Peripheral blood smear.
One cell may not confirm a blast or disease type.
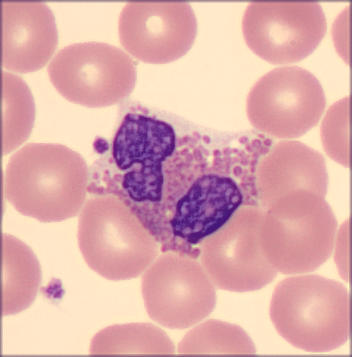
Eosinophil.